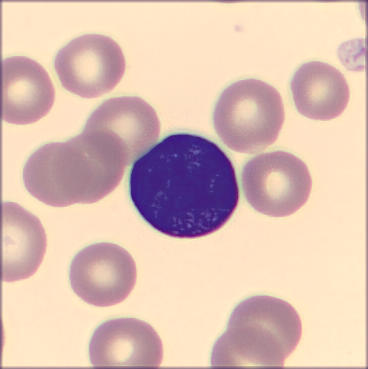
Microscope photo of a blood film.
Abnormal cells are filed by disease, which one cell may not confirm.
Lymphoblast.